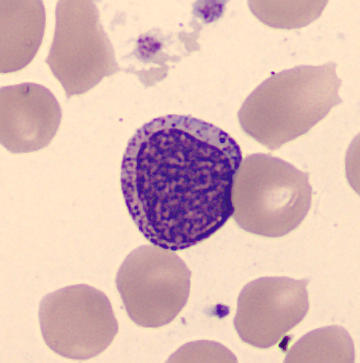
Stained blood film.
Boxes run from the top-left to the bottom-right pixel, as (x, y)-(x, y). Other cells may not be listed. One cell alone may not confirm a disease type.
Myelocyte: (117, 112)-(243, 254)